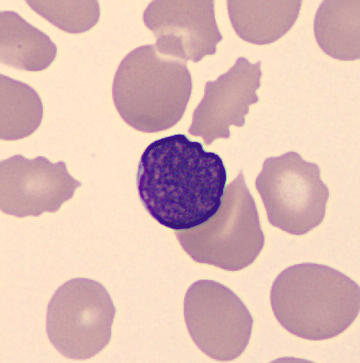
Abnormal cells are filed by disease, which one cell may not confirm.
Peripheral blood smear.
This is a follicular lymphoma cell.